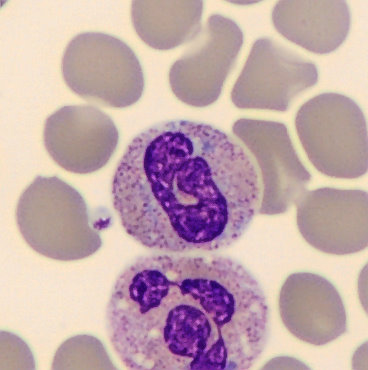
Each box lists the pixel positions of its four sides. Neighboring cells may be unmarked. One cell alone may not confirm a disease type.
Blood smear, cell morphology.
Neutrophil: left=102, top=247, right=271, bottom=370
Neutrophil: left=110, top=117, right=260, bottom=257